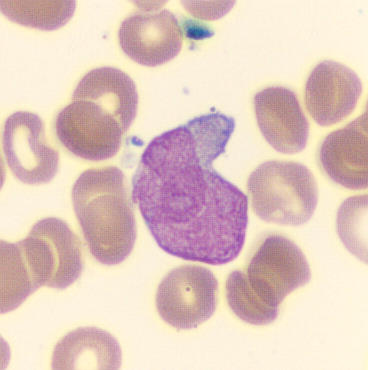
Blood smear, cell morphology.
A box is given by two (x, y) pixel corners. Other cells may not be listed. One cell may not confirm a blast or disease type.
(130, 110)-(252, 269): acute promyelocytic leukemia (AML-M3) cell